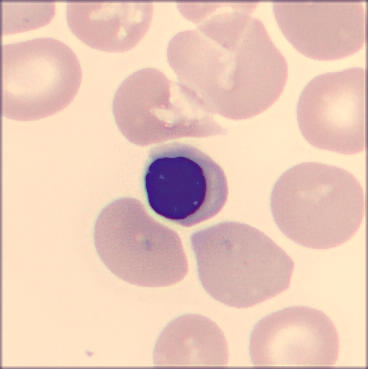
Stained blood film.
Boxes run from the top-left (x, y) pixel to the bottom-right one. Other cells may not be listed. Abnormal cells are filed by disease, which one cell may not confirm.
Erythroblast: (139, 141) to (230, 227)